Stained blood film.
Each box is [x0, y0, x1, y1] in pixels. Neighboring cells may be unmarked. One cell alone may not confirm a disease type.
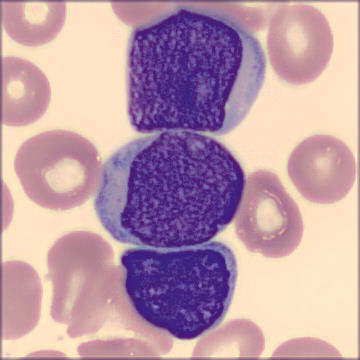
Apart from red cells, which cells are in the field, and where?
3 cells are marked: undifferentiated blast (3).
Undifferentiated blast: [94, 126, 249, 250]
Undifferentiated blast: [119, 238, 240, 340]
Undifferentiated blast: [122, 5, 265, 141]